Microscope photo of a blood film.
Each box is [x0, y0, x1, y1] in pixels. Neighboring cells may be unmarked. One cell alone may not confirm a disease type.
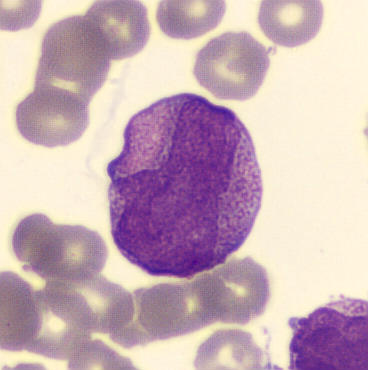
Acute promyelocytic leukemia (AML-M3) cell: [104, 89, 268, 279]